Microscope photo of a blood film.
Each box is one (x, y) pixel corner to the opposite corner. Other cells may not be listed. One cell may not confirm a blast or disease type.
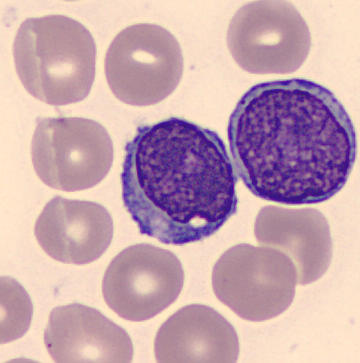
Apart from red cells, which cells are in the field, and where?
Chronic lymphocytic leukemia cell: (120, 113) to (238, 248)
Chronic lymphocytic leukemia cell: (226, 76) to (357, 206)